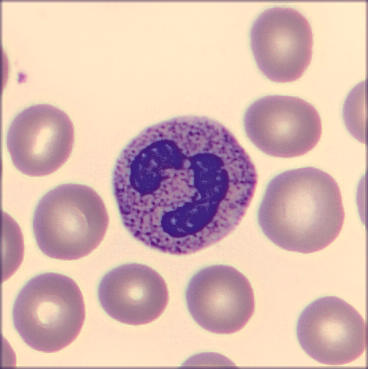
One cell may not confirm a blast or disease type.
Stained blood film.
Classified as a neutrophil.